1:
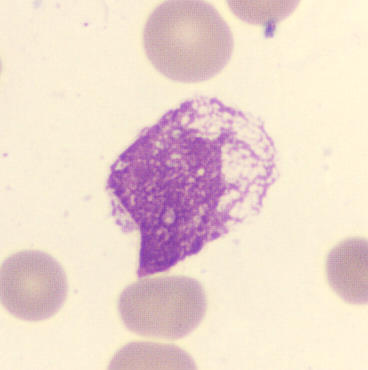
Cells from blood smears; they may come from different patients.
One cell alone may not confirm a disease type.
Lysed cell.
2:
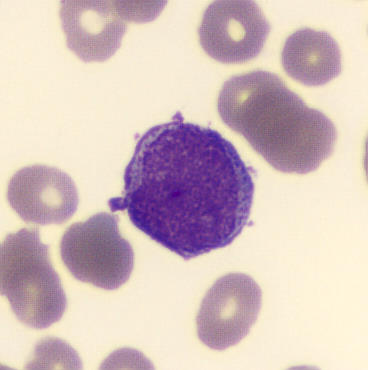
Acute promyelocytic leukemia (AML-M3) cell.
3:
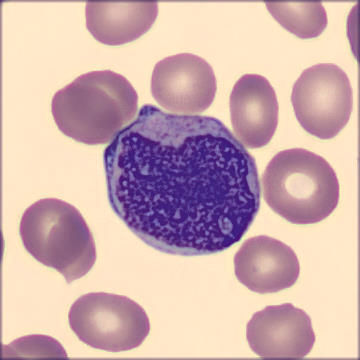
Acute promyelocytic leukemia (AML-M3) cell.
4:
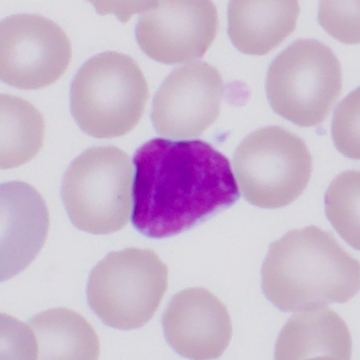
Follicular lymphoma cell.